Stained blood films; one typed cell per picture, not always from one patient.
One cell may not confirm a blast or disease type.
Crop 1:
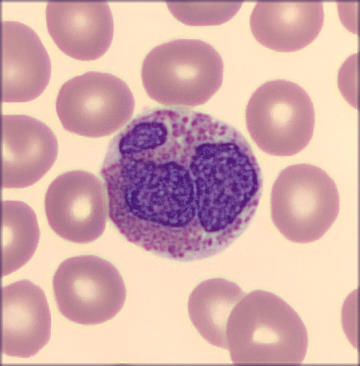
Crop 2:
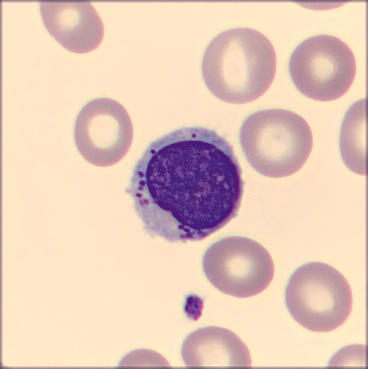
Crop 1: eosinophil
Crop 2: large granular lymphocyte